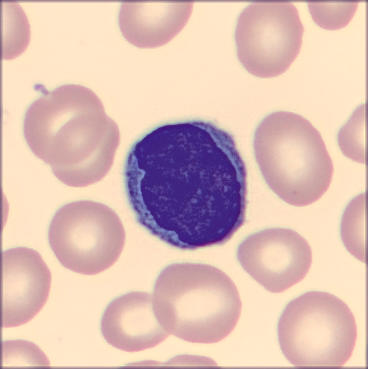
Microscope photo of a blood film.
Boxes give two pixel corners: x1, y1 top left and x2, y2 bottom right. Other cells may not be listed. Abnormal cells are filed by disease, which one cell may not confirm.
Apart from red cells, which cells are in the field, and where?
Sézary cell: x1=121 y1=116 x2=250 y2=251